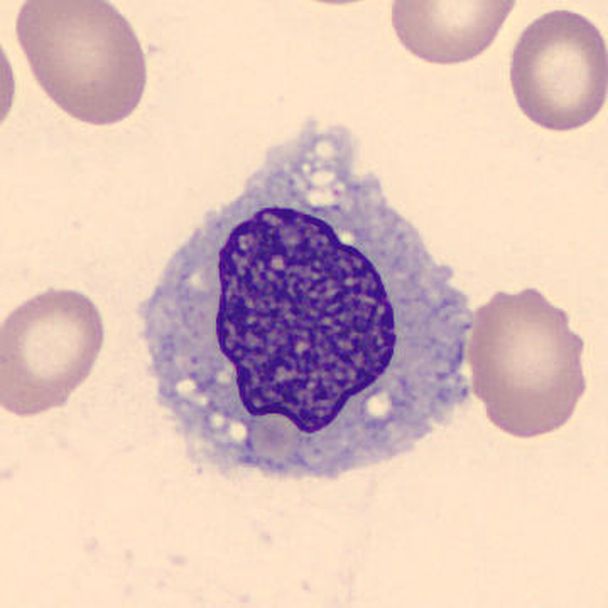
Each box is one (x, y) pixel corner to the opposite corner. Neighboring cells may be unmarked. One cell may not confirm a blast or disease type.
Blood smear, cell morphology.
(141, 126) to (471, 491): monocyte